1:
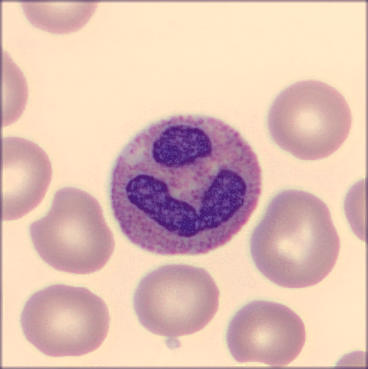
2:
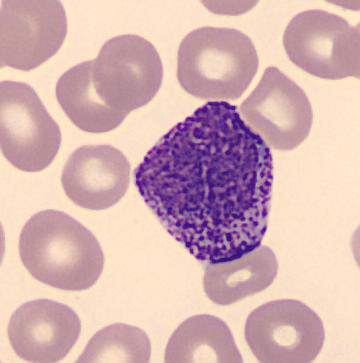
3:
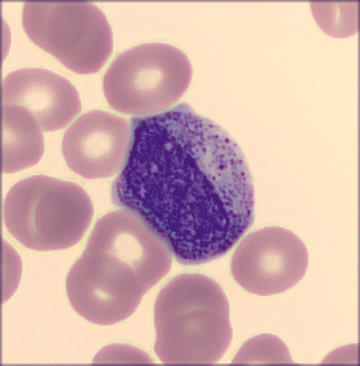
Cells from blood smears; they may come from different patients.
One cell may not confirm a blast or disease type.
1: eosinophil
2: myelocyte
3: myelocyte